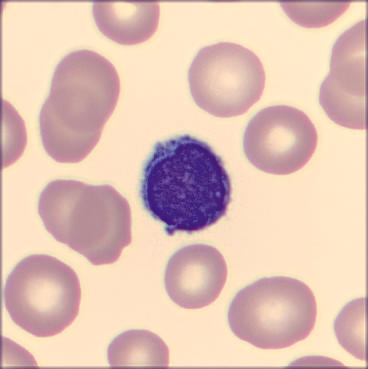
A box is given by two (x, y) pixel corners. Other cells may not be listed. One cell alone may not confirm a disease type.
Stained blood film.
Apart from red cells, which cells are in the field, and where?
Lymphocyte: (137, 132)-(232, 235)